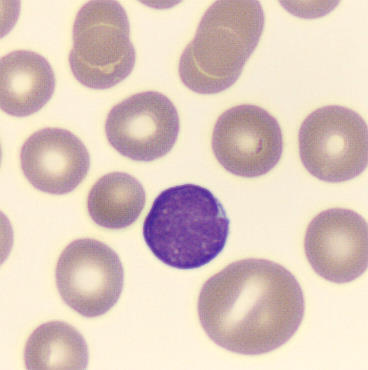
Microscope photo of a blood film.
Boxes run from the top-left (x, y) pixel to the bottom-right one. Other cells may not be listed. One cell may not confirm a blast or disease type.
(142, 180) to (231, 270): follicular lymphoma cell